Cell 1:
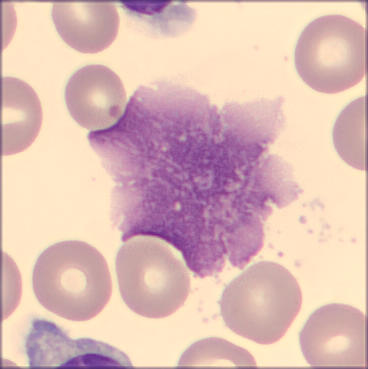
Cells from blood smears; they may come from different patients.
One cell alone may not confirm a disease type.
Lysed cell.
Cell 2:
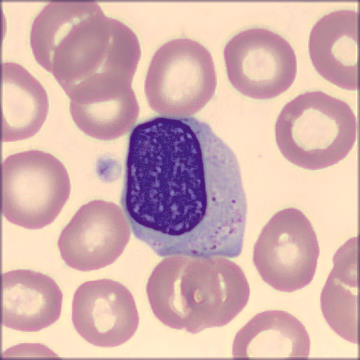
Large granular lymphocyte.
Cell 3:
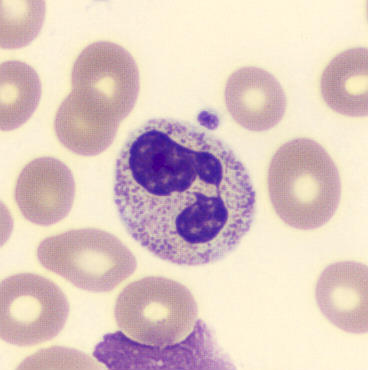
Neutrophil.